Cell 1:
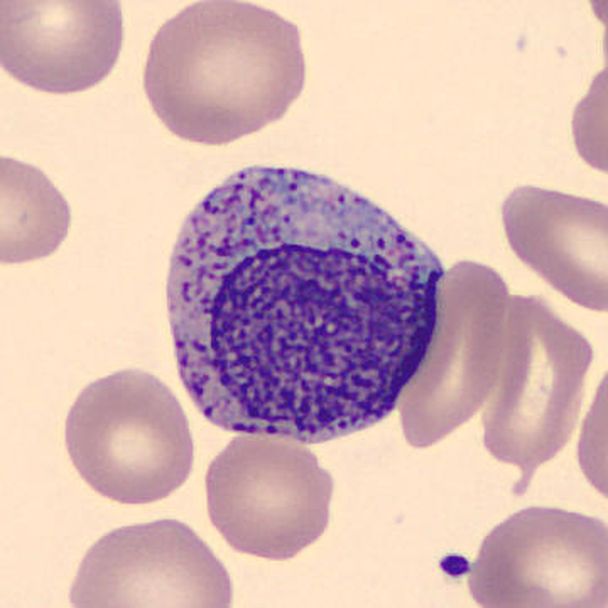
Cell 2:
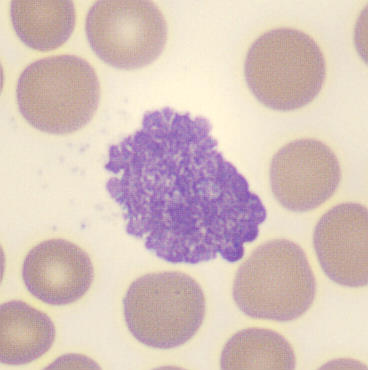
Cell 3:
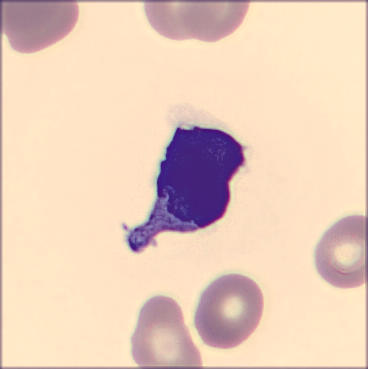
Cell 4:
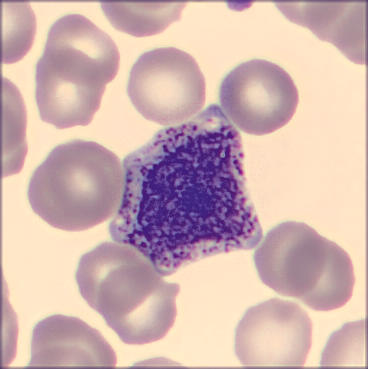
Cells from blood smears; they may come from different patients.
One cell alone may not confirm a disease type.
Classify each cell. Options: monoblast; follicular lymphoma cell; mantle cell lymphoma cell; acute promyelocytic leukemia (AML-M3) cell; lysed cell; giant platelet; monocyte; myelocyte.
Cell 1: myelocyte
Cell 2: lysed cell
Cell 3: acute promyelocytic leukemia (AML-M3) cell
Cell 4: myelocyte